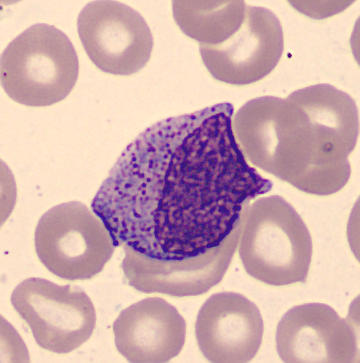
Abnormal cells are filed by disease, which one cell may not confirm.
Microscope photo of a blood film.
Classified as a myelocyte.